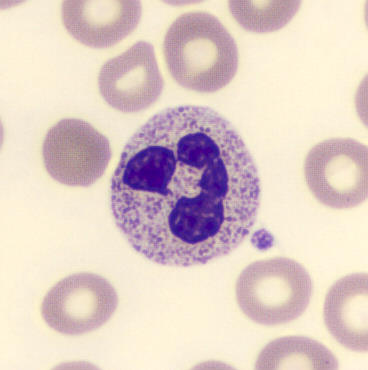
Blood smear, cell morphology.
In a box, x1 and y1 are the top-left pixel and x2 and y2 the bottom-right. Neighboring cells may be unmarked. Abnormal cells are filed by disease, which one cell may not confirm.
Neutrophil: x1=108 y1=104 x2=262 y2=270